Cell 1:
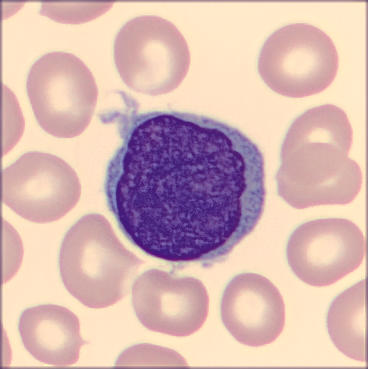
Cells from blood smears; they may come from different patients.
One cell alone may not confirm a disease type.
Sézary cell.
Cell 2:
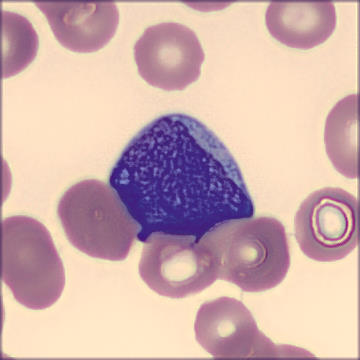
Undifferentiated blast.
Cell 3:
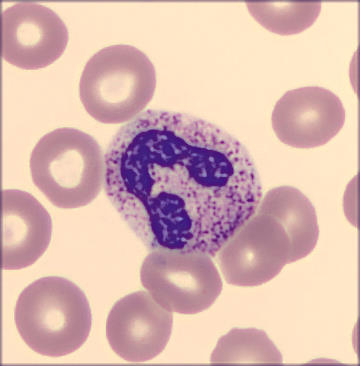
Neutrophil.
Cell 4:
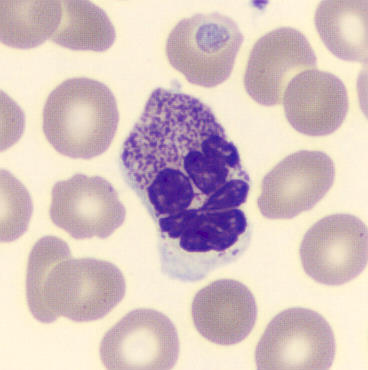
Neutrophil.
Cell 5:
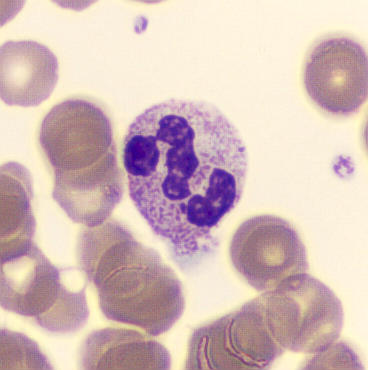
Neutrophil.
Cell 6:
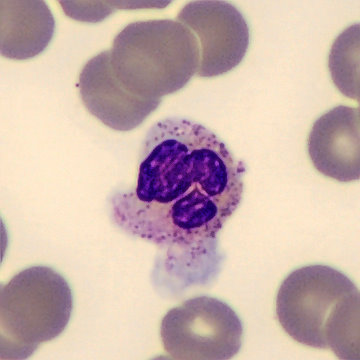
Neutrophil.